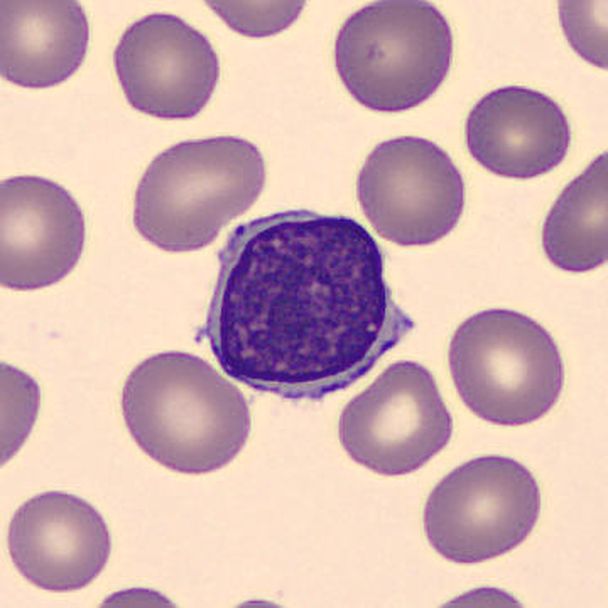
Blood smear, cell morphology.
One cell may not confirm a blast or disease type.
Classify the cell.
Marginal zone lymphoma cell.